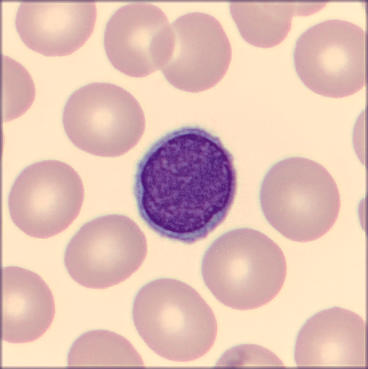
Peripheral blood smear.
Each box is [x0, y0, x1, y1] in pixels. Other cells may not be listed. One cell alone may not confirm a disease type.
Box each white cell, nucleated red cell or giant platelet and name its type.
Lymphocyte: [132, 123, 237, 244]